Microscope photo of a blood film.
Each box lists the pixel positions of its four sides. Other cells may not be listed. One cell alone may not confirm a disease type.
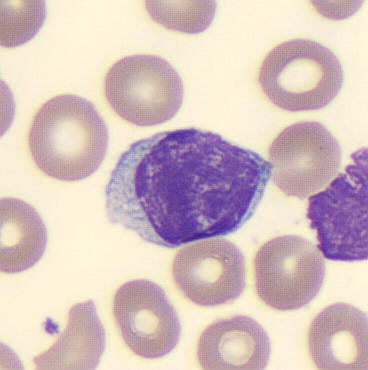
left=102, top=122, right=274, bottom=251: chronic lymphocytic leukemia cell
left=306, top=140, right=368, bottom=266: chronic lymphocytic leukemia cell